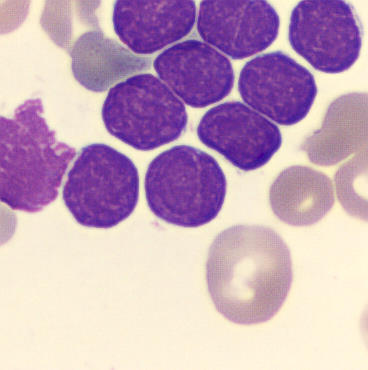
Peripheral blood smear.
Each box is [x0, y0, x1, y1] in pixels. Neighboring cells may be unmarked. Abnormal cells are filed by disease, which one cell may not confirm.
Follicular lymphoma cell: [56, 141, 128, 254]
Follicular lymphoma cell: [83, 58, 180, 143]
Follicular lymphoma cell: [151, 138, 228, 228]
Follicular lymphoma cell: [238, 34, 320, 124]
4 cells are marked: follicular lymphoma cell (4).